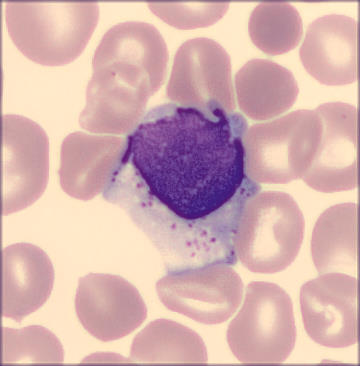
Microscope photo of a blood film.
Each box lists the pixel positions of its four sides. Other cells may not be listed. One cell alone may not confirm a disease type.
left=107, top=101, right=257, bottom=273: large granular lymphocyte